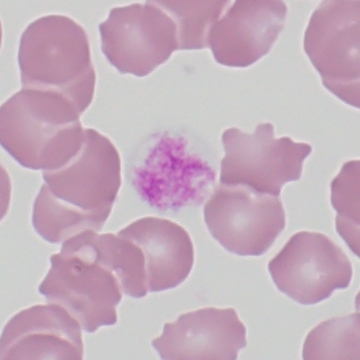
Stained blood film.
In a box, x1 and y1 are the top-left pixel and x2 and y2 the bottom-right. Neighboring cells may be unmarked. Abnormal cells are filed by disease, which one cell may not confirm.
Giant platelet: x1=122 y1=123 x2=219 y2=213